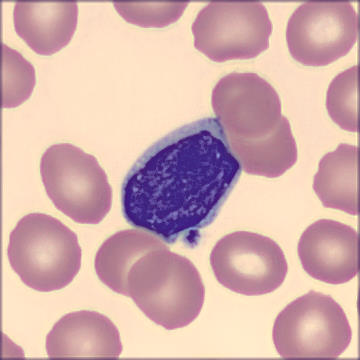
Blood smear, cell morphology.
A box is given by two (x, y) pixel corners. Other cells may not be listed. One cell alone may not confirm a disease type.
Chronic lymphocytic leukemia cell: (119, 115)-(243, 244)